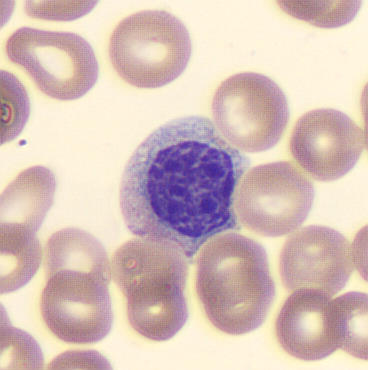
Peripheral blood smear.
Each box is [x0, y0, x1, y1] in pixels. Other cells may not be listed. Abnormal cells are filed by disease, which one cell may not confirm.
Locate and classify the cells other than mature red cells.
Myelocyte: [118, 111, 248, 257]